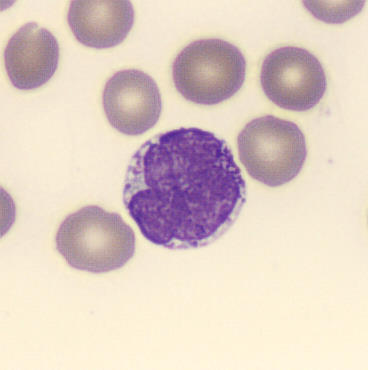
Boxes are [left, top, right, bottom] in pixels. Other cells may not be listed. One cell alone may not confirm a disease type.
Microscope photo of a blood film.
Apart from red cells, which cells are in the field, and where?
Basophil: [121, 124, 248, 252]